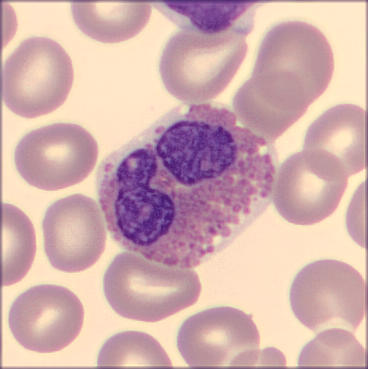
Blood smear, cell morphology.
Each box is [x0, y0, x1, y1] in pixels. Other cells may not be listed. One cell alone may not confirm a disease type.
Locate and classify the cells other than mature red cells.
Eosinophil: [94, 102, 277, 271]